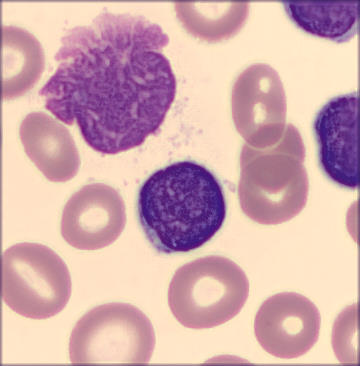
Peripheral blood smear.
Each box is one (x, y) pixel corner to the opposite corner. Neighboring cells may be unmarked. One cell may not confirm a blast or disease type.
3 cells are marked: chronic lymphocytic leukemia cell (2) and lysed cell (1).
Lysed cell: (36, 14) to (169, 135)
Chronic lymphocytic leukemia cell: (134, 157) to (228, 256)
Chronic lymphocytic leukemia cell: (299, 76) to (360, 209)